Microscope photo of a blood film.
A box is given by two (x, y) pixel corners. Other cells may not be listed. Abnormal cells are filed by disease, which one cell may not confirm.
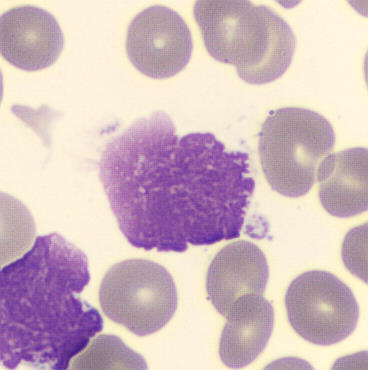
Lysed cell: (98, 111)-(257, 256)